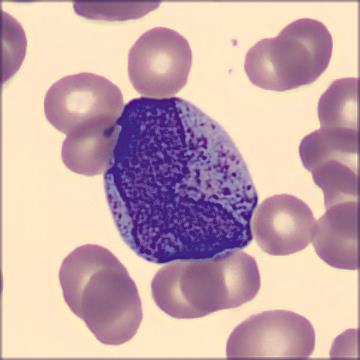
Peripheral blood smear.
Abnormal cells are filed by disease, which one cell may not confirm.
Cell type: acute promyelocytic leukemia (AML-M3) cell.